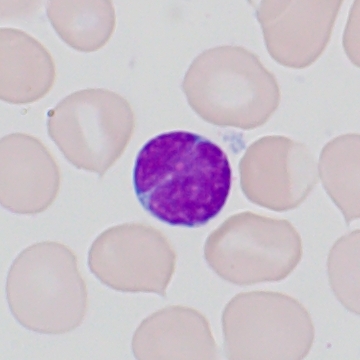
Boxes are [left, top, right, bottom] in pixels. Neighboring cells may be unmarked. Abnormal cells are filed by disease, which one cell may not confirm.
Peripheral blood smear.
Follicular lymphoma cell: [129, 126, 235, 229]